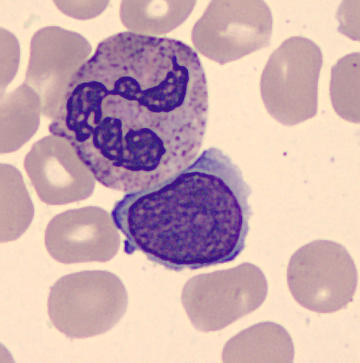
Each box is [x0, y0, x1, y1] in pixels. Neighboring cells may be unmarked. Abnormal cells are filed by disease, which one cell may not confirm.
Stained blood film.
[114, 147, 254, 274]: hyperbasophilic/activated lymphocyte